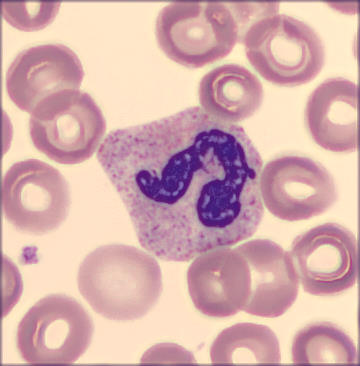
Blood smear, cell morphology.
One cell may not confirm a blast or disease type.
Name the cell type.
Neutrophil.